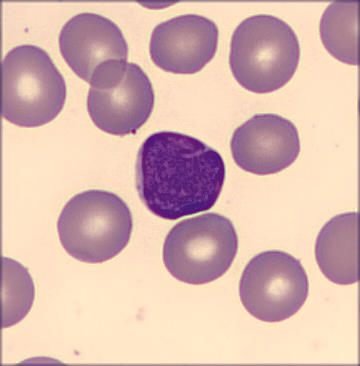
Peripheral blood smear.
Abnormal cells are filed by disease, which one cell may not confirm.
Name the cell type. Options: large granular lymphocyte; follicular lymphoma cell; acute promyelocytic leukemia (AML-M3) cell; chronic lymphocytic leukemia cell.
This is a follicular lymphoma cell.